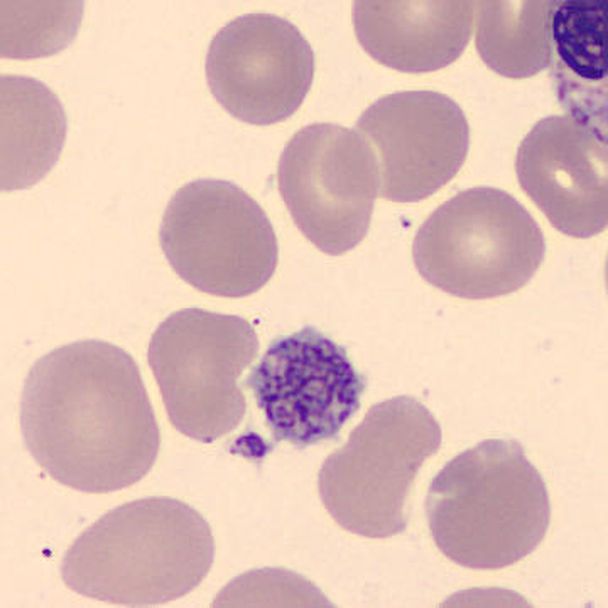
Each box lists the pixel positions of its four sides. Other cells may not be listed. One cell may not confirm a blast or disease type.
Peripheral blood smear.
Giant platelet: left=253, top=325, right=364, bottom=447